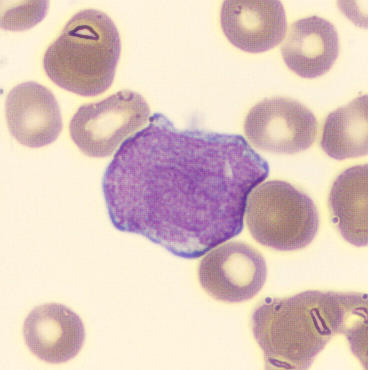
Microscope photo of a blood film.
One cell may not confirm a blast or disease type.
Cell type: acute promyelocytic leukemia (AML-M3) cell.